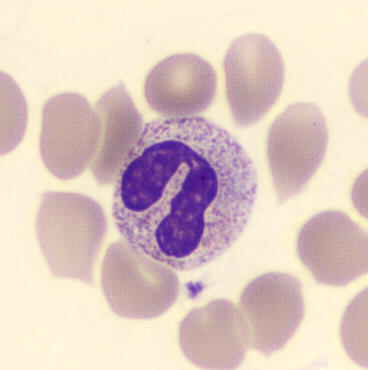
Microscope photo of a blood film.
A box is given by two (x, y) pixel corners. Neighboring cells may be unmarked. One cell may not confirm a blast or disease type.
Neutrophil: (111, 114)-(259, 273)